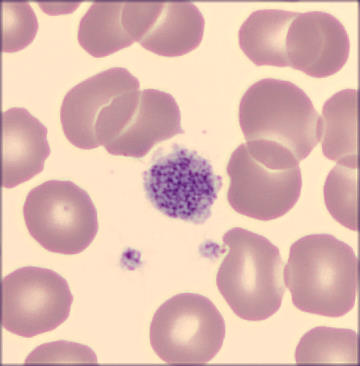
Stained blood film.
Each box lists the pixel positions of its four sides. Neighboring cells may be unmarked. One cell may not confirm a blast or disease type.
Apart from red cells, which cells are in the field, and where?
Giant platelet: left=140, top=146, right=220, bottom=223